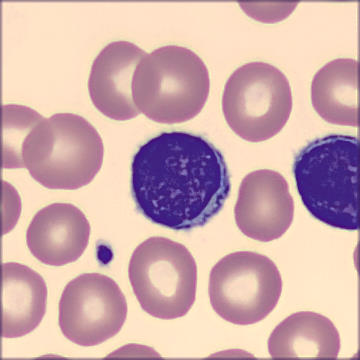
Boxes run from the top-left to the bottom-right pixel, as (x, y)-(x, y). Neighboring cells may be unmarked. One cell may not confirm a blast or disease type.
Peripheral blood smear.
(128, 129)-(232, 231): chronic lymphocytic leukemia cell
(292, 132)-(358, 231): chronic lymphocytic leukemia cell